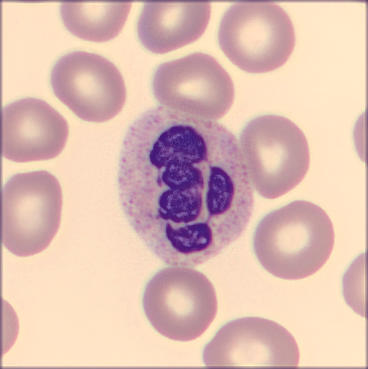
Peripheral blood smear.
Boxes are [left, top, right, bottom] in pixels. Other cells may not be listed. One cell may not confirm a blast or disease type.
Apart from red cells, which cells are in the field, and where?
Neutrophil: [113, 105, 255, 268]